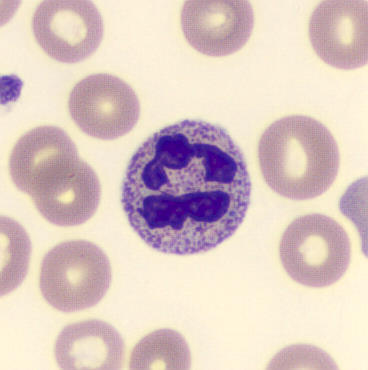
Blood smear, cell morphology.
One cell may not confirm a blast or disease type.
This is a neutrophil.